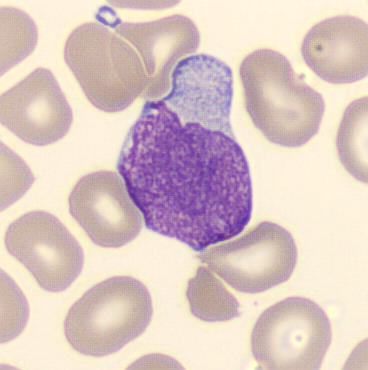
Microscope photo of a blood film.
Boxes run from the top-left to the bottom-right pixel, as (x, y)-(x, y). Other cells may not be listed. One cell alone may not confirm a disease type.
(116, 50)-(257, 254): myeloblast